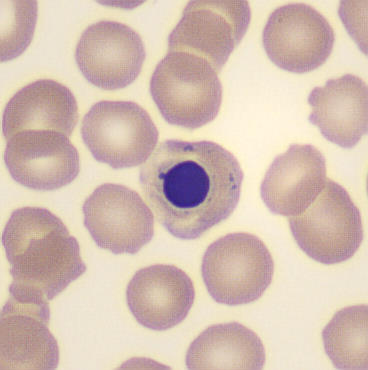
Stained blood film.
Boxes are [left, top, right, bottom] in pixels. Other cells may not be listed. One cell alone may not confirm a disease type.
Erythroblast: [139, 134, 244, 241]